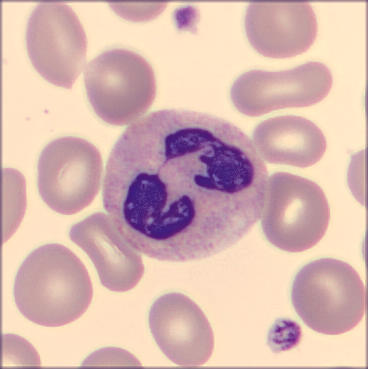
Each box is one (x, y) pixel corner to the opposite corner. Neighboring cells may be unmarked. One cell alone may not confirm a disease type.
Blood smear, cell morphology.
Neutrophil: (101, 107) to (269, 262)